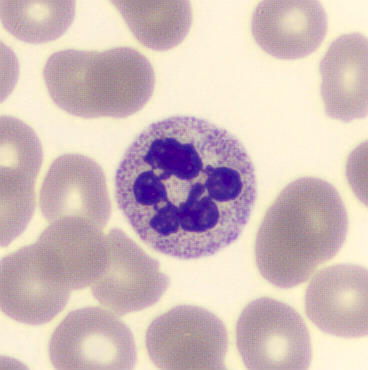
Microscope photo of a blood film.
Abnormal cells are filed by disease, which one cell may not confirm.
Classified as a neutrophil.